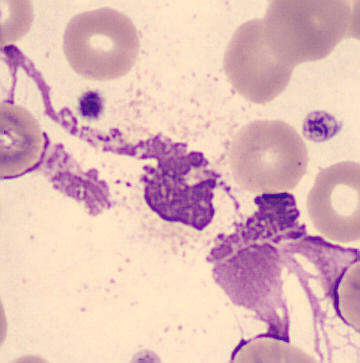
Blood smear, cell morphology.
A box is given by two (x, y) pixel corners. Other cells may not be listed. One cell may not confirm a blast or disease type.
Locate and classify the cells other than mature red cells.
Lysed cell: (108, 162)-(331, 344)